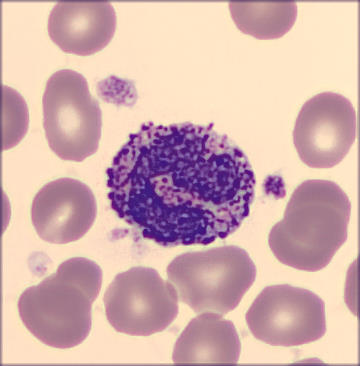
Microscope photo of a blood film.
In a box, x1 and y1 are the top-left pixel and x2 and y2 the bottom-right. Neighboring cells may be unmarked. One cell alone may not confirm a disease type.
Basophil: x1=102 y1=119 x2=256 y2=250